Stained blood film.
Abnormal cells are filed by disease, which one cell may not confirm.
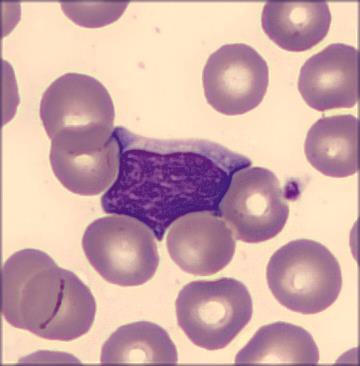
This is a hyperbasophilic/activated lymphocyte.